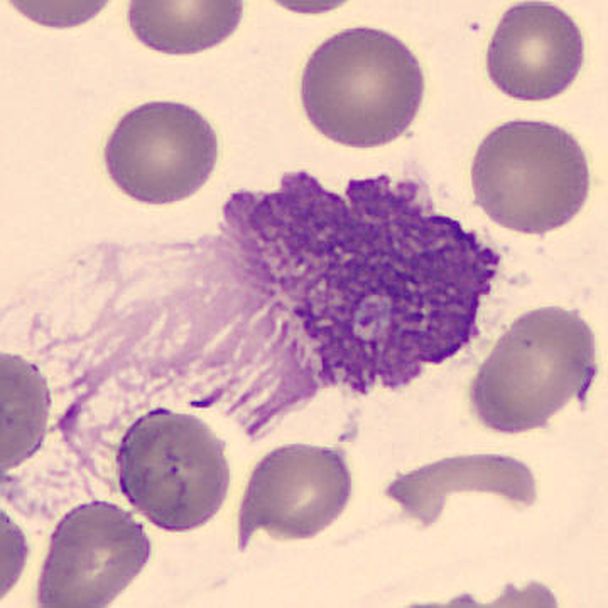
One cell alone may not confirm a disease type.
Peripheral blood smear.
Lysed cell.